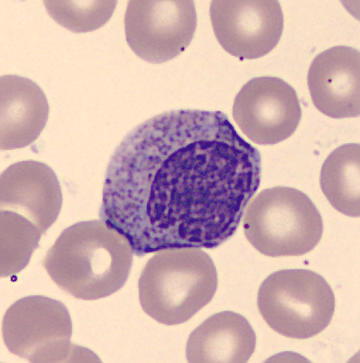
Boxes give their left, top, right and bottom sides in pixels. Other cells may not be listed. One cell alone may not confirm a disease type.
Stained blood film.
Myelocyte: left=99, top=105, right=263, bottom=255